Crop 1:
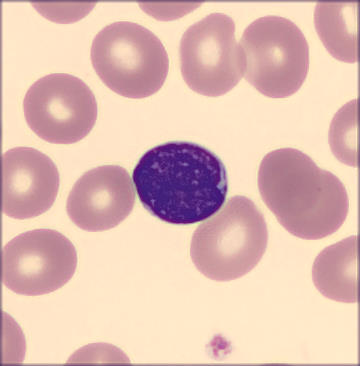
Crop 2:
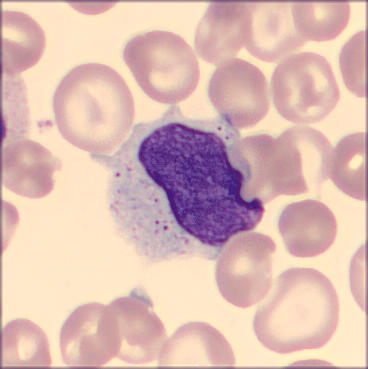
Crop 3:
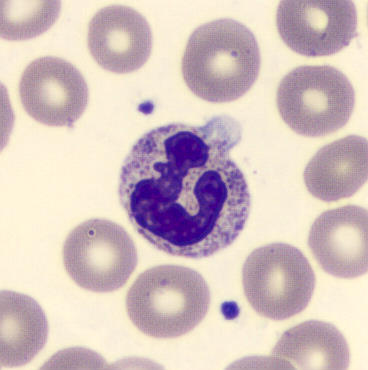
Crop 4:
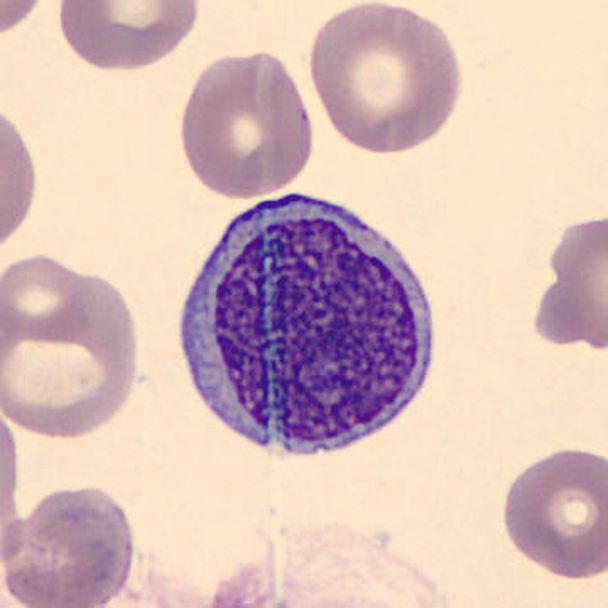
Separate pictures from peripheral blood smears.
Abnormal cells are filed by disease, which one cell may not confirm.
Crop 1: follicular lymphoma cell
Crop 2: large granular lymphocyte
Crop 3: neutrophil
Crop 4: myeloblast